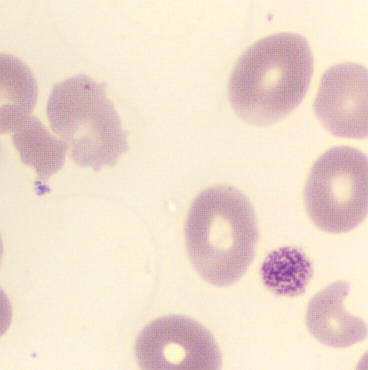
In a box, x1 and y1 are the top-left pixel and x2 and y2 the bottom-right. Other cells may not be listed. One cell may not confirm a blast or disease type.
Microscope photo of a blood film.
Giant platelet: x1=245 y1=229 x2=330 y2=313